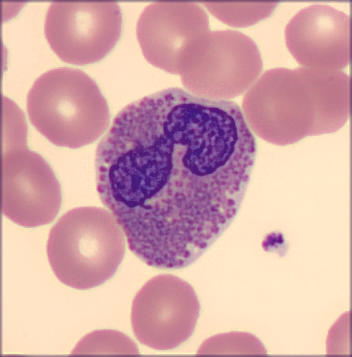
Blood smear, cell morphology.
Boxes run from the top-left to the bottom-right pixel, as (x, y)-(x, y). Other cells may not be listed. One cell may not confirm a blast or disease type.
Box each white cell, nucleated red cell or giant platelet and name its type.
Eosinophil: (94, 84)-(259, 270)